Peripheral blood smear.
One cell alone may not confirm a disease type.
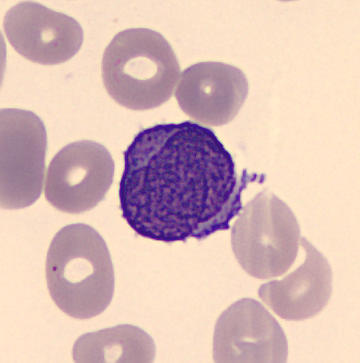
Acute promyelocytic leukemia (AML-M3) cell.